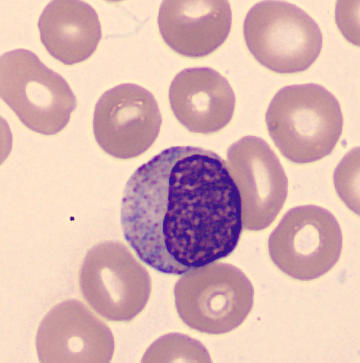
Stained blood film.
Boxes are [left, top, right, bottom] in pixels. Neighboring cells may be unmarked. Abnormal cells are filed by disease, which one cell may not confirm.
[119, 141, 245, 277]: myelocyte